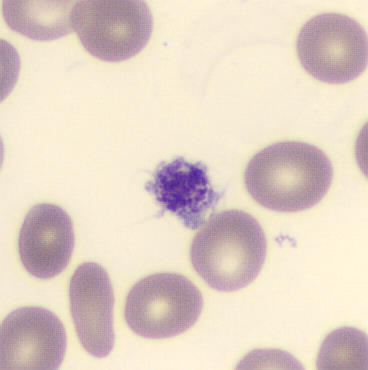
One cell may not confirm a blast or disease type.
Peripheral blood smear.
Cell type: giant platelet.